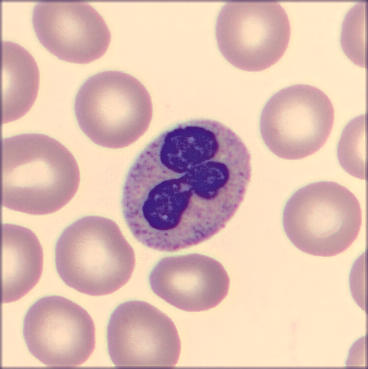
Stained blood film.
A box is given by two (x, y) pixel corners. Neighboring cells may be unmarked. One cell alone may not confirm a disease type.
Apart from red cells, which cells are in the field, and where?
Neutrophil: (120, 117)-(253, 253)